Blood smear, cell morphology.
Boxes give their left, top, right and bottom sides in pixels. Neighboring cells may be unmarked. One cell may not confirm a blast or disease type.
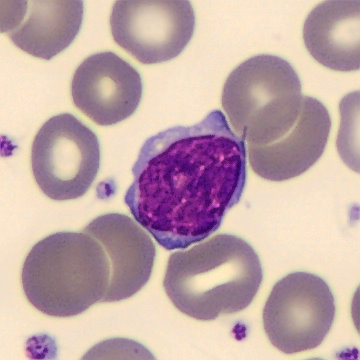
left=124, top=110, right=249, bottom=251: lymphocyte